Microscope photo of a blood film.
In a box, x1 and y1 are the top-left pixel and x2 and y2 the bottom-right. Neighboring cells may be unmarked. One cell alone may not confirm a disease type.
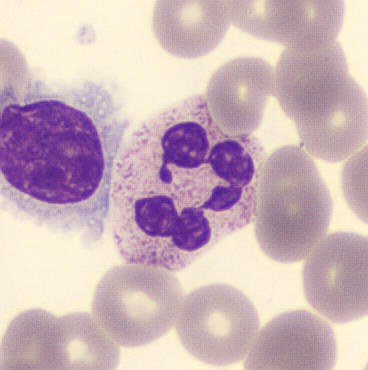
Neutrophil: x1=110 y1=93 x2=264 y2=273